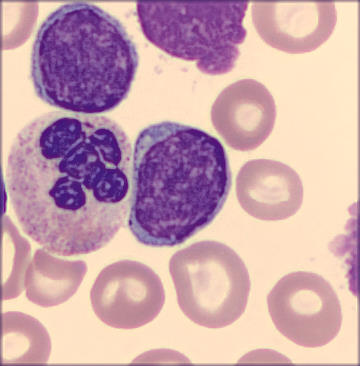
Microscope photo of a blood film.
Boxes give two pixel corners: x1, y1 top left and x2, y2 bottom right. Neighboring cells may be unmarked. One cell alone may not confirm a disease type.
Chronic lymphocytic leukemia cell: x1=29 y1=1 x2=139 y2=116
Chronic lymphocytic leukemia cell: x1=126 y1=119 x2=232 y2=248
Chronic lymphocytic leukemia cell: x1=136 y1=0 x2=252 y2=109
3 cells are marked: chronic lymphocytic leukemia cell (3).